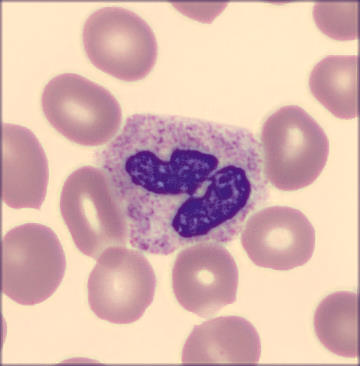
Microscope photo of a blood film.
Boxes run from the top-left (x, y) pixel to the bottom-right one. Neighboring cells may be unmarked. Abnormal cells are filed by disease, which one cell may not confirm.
(98, 112) to (268, 258): neutrophil